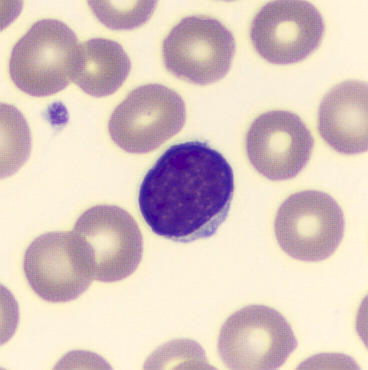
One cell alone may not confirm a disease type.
Peripheral blood smear.
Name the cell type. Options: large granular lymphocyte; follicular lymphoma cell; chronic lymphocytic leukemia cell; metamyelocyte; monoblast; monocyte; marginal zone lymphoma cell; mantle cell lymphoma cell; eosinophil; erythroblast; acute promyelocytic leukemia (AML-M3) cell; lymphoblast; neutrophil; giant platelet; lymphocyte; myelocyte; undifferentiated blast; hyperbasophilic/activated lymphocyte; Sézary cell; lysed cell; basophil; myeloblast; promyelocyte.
Marginal zone lymphoma cell.